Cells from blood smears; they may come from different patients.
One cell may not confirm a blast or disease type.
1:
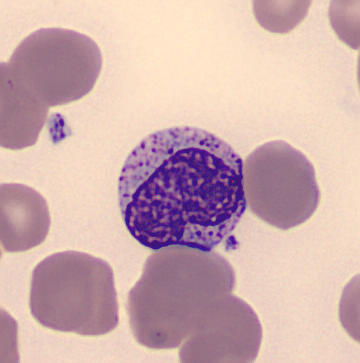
Metamyelocyte.
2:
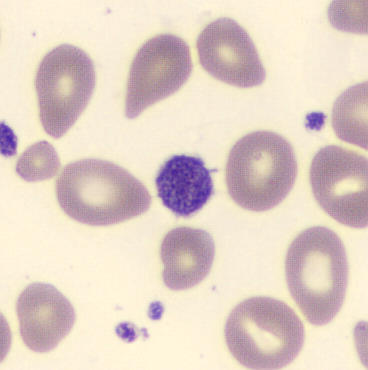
Giant platelet.
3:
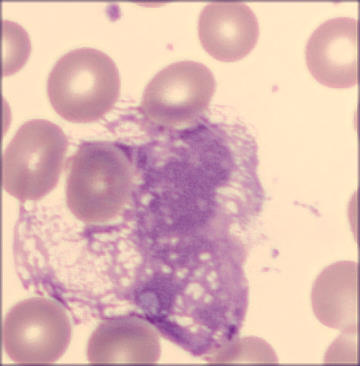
Lysed cell.
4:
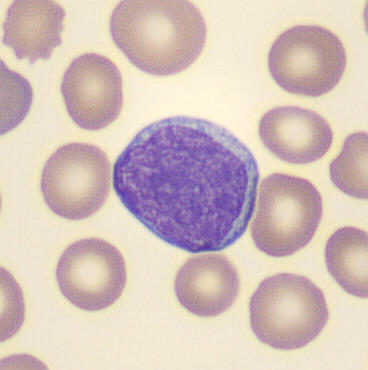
Undifferentiated blast.